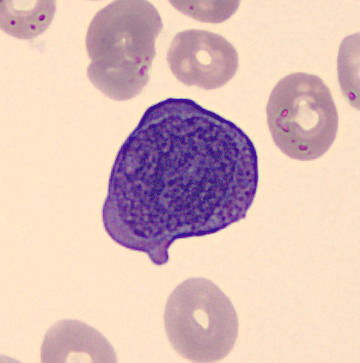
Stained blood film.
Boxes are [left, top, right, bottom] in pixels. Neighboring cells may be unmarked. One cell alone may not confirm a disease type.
[101, 96, 261, 263]: acute promyelocytic leukemia (AML-M3) cell